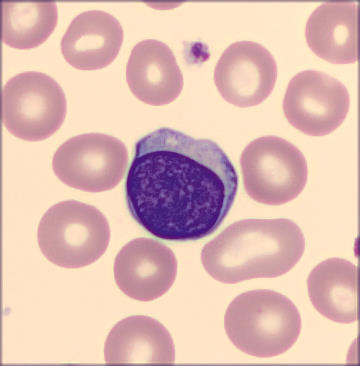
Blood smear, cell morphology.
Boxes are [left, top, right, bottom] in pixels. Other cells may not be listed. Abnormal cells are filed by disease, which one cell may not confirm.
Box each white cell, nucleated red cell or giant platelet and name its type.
Lymphocyte: [124, 125, 237, 241]